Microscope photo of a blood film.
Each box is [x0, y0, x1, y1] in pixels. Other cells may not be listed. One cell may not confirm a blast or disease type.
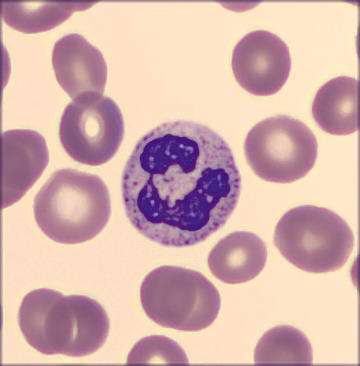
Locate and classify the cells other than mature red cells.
Neutrophil: [120, 117, 242, 248]